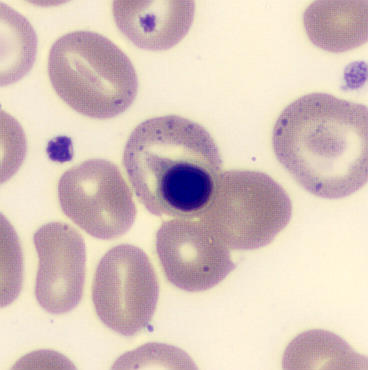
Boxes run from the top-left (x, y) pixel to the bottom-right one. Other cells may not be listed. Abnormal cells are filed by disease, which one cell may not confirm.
Microscope photo of a blood film.
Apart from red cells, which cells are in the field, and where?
Erythroblast: (123, 113) to (223, 217)